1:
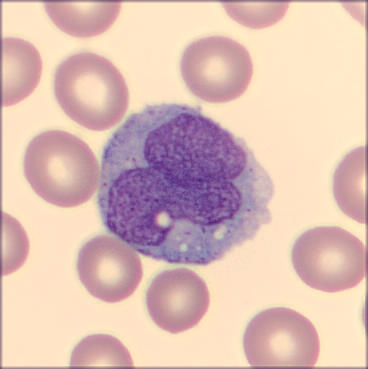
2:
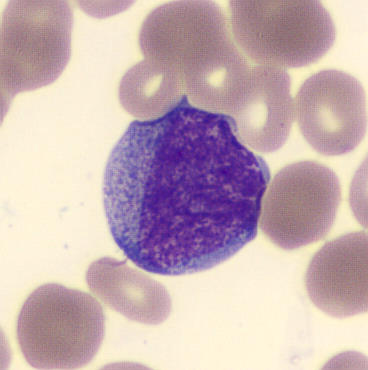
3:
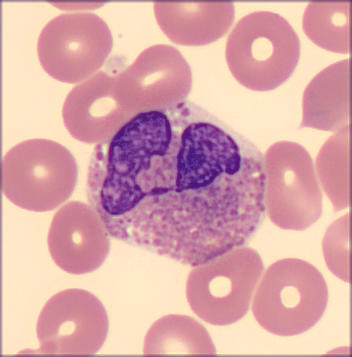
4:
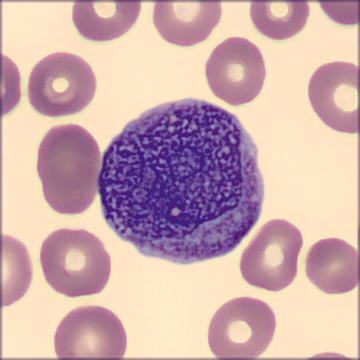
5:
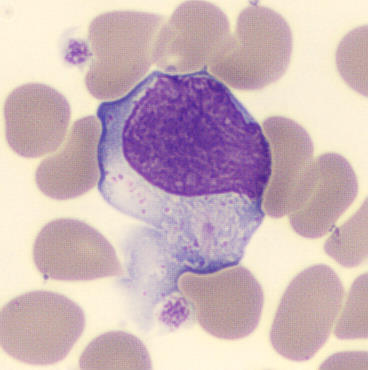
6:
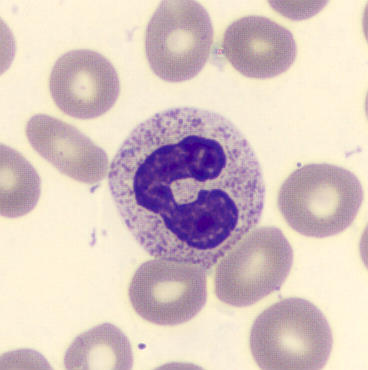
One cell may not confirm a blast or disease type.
Separate pictures from peripheral blood smears.
1: monocyte
2: monoblast
3: eosinophil
4: acute promyelocytic leukemia (AML-M3) cell
5: hyperbasophilic/activated lymphocyte
6: neutrophil